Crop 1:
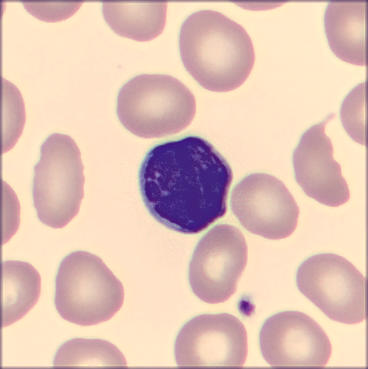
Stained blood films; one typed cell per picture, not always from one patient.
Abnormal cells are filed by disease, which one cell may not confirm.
Chronic lymphocytic leukemia cell.
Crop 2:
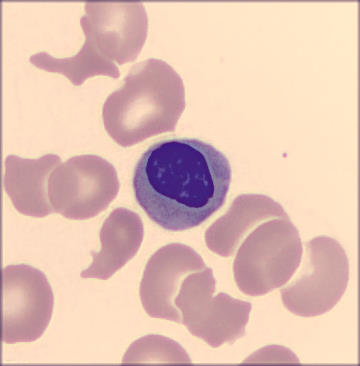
Erythroblast.
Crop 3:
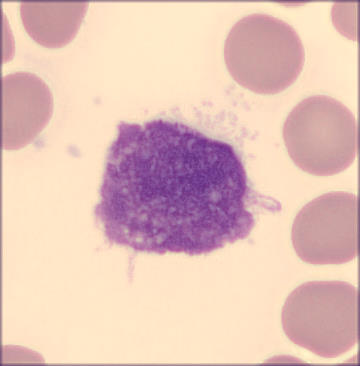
Lysed cell.
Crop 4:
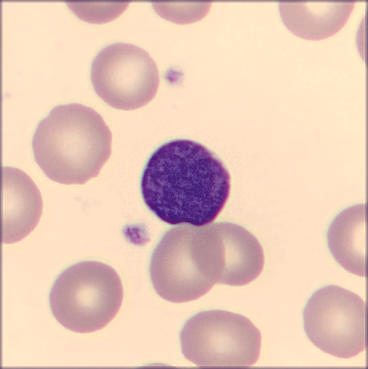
Follicular lymphoma cell.